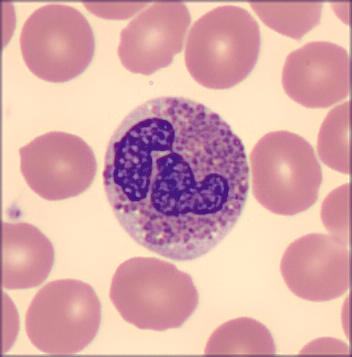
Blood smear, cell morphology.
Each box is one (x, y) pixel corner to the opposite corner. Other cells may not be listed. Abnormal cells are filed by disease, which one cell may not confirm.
Eosinophil: (99, 95) to (250, 263)